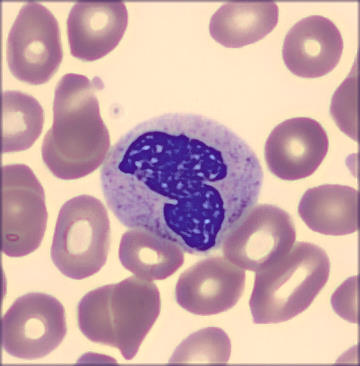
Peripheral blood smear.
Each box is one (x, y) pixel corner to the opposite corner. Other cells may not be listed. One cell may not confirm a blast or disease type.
Neutrophil: (100, 109) to (262, 255)